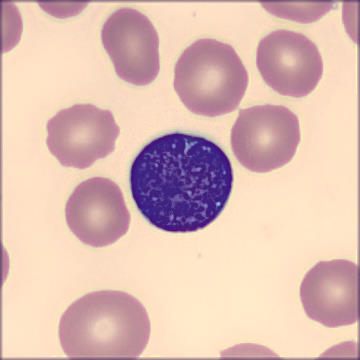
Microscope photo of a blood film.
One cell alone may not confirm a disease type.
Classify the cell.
This is a lymphoblast.